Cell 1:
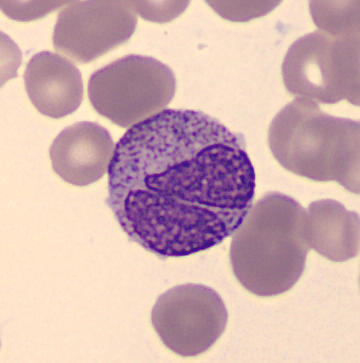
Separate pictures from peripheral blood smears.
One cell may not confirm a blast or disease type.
Metamyelocyte.
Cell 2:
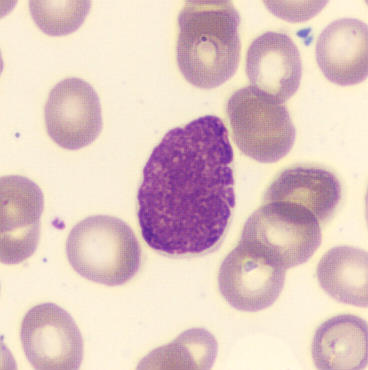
Lymphoblast.